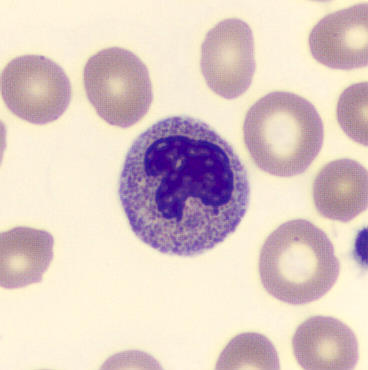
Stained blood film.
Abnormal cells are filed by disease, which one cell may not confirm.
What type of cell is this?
Neutrophil.